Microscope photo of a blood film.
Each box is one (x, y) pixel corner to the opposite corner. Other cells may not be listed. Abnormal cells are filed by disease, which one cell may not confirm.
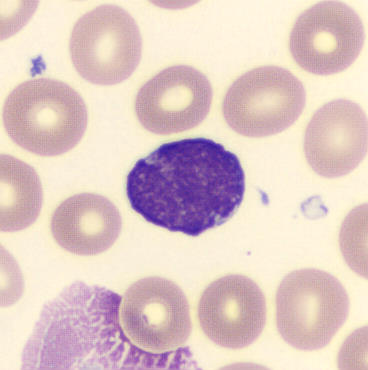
Lysed cell: (11, 265) to (195, 370)
Mantle cell lymphoma cell: (124, 135) to (247, 239)